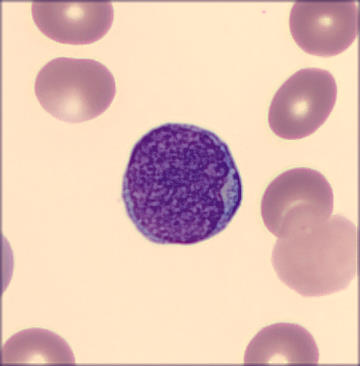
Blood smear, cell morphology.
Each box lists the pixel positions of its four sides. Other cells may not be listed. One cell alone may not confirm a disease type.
Lymphoblast: left=120, top=120, right=244, bottom=247